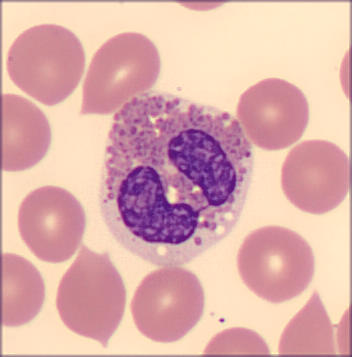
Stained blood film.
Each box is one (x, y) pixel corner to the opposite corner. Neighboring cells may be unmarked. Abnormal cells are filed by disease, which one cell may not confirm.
(97, 89) to (255, 269): eosinophil